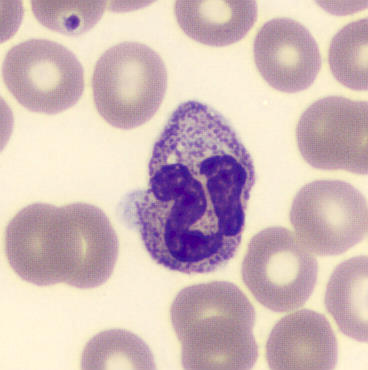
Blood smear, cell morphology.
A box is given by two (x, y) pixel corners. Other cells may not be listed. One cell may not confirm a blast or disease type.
Neutrophil: (127, 100)-(259, 277)